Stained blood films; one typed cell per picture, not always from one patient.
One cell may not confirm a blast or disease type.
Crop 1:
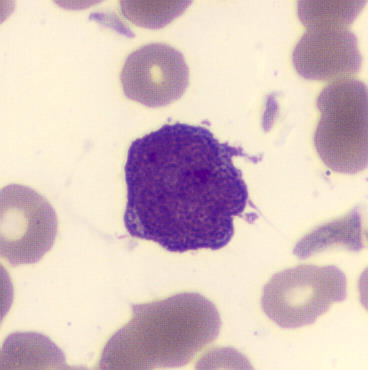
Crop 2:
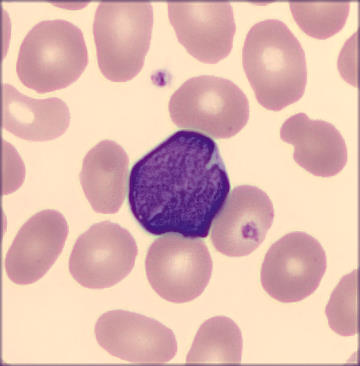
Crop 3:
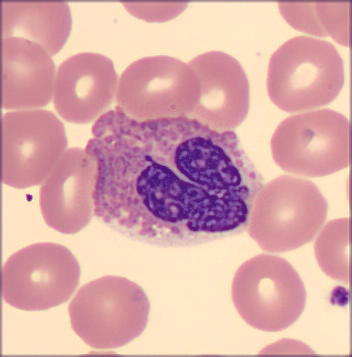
Crop 1: acute promyelocytic leukemia (AML-M3) cell
Crop 2: lymphoblast
Crop 3: eosinophil